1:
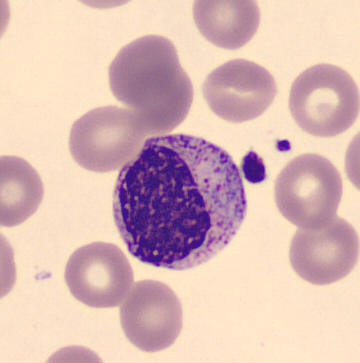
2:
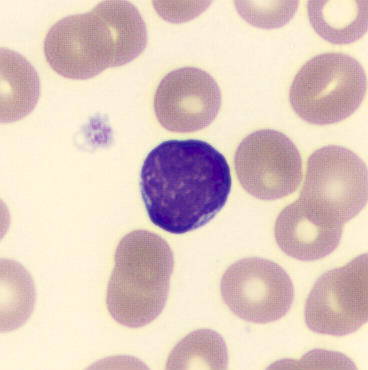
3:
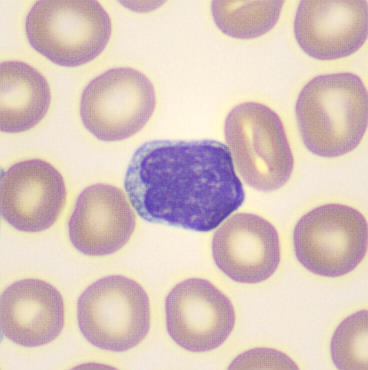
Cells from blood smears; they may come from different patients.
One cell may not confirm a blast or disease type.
1: myelocyte
2: lymphocyte
3: chronic lymphocytic leukemia cell